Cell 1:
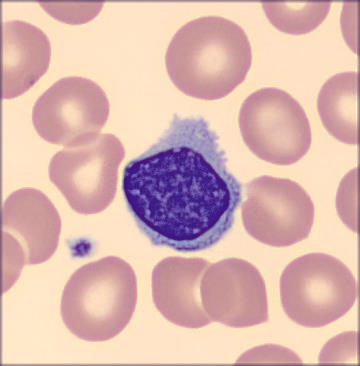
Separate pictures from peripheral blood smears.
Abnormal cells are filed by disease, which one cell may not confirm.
Marginal zone lymphoma cell.
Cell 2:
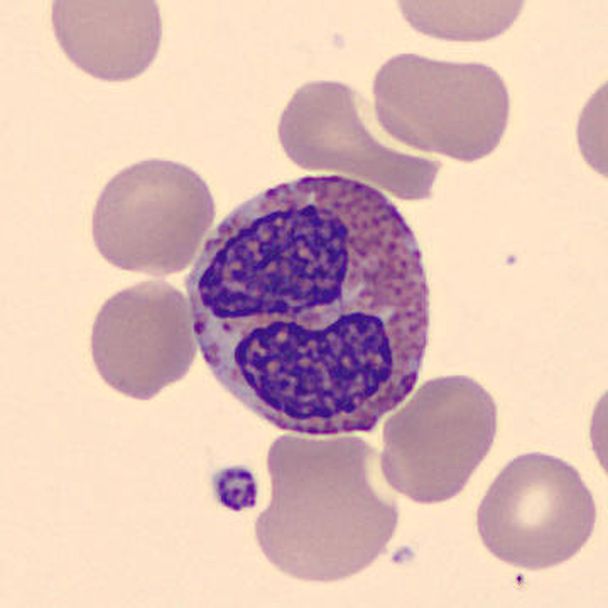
Eosinophil.
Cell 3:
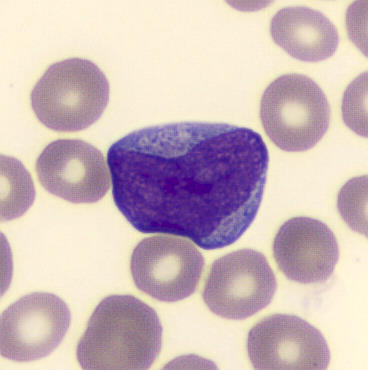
Undifferentiated blast.
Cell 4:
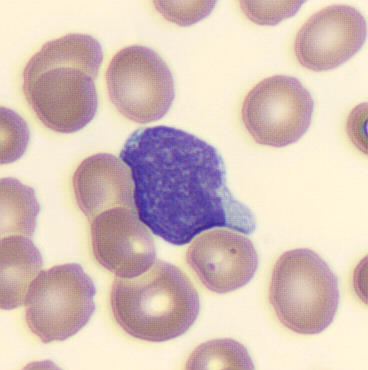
Lymphoblast.
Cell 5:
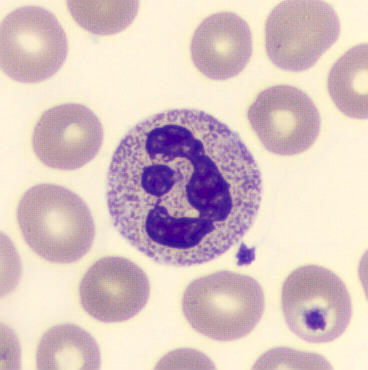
Neutrophil.
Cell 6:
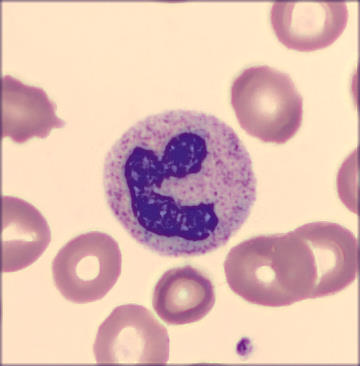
Neutrophil.
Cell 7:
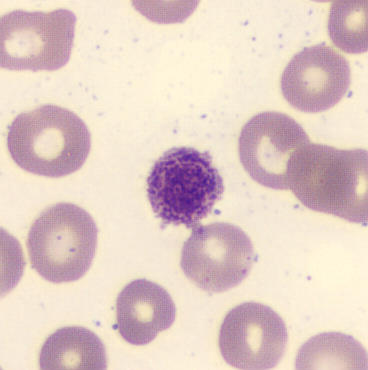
Giant platelet.
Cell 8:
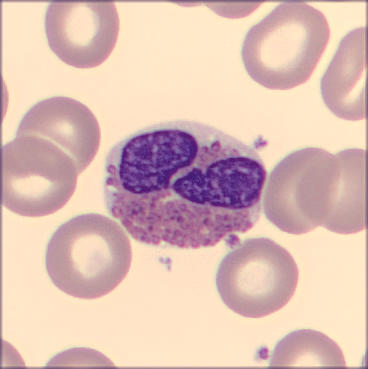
Eosinophil.